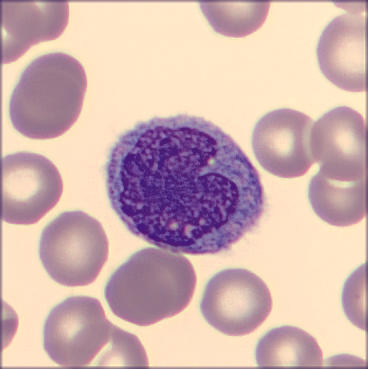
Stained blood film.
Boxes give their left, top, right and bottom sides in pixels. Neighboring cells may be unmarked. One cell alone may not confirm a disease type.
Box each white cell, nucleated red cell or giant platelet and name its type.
Monocyte: left=103, top=110, right=265, bottom=257